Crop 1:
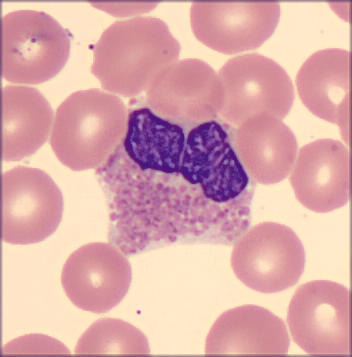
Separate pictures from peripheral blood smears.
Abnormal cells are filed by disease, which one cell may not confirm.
Eosinophil.
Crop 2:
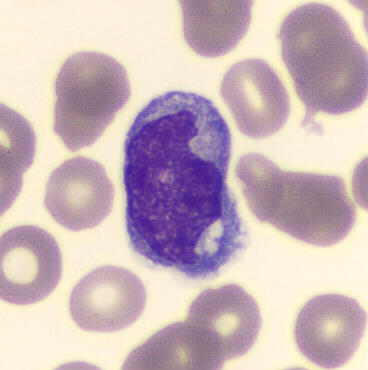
Monocyte.